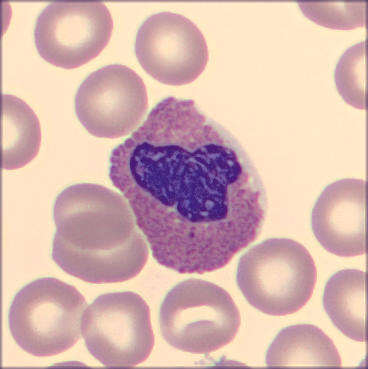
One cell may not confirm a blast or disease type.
Stained blood film.
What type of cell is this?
The cell is an eosinophil.